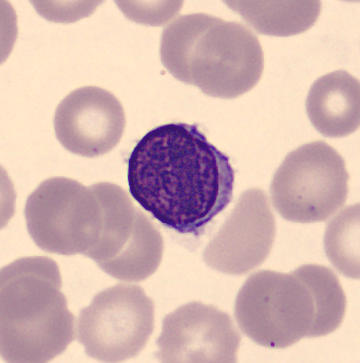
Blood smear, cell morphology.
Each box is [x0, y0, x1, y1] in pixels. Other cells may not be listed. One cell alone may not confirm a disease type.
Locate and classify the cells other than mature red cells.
Lymphocyte: [127, 121, 237, 243]